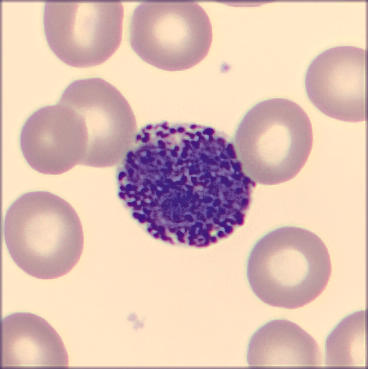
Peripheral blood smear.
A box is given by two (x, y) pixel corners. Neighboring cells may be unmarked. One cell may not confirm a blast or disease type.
(115, 118)-(253, 249): basophil